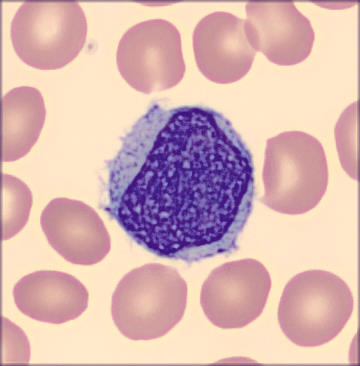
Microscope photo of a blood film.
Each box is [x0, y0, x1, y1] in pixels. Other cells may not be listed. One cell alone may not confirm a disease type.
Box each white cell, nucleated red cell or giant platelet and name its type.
Marginal zone lymphoma cell: [99, 102, 256, 265]